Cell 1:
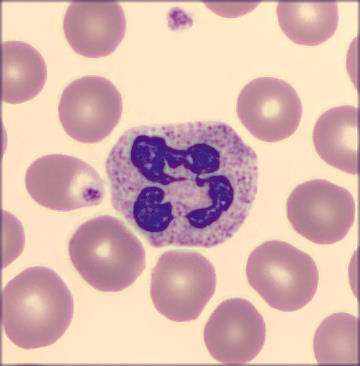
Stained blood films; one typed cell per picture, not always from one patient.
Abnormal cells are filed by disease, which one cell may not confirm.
Neutrophil.
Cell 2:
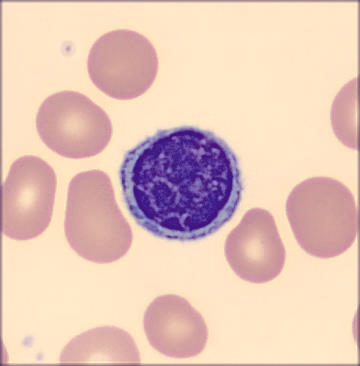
Lymphocyte.